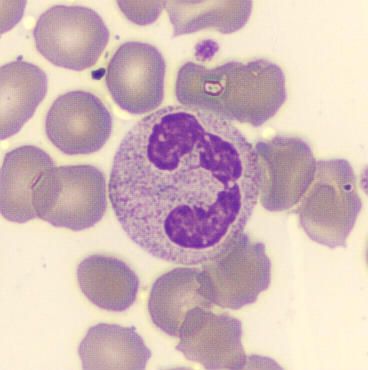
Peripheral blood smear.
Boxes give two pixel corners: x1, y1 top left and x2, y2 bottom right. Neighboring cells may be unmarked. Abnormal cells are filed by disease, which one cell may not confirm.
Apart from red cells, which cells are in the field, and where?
Neutrophil: x1=105 y1=106 x2=262 y2=265